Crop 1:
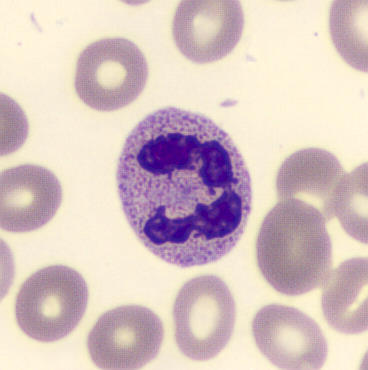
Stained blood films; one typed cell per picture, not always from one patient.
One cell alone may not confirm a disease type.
Neutrophil.
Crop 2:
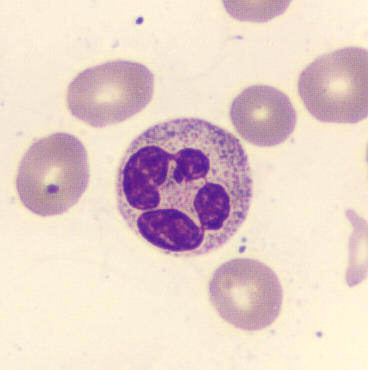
Neutrophil.
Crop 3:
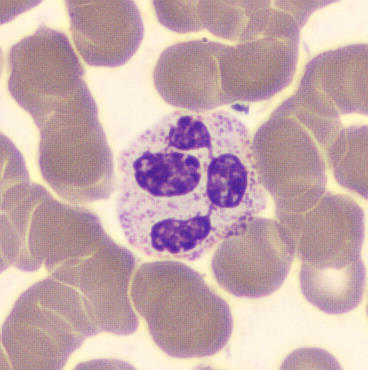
Neutrophil.